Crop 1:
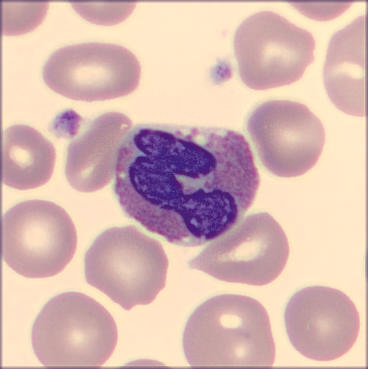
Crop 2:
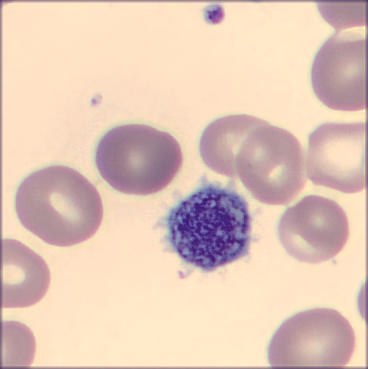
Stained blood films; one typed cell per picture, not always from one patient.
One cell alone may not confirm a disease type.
Crop 1: eosinophil
Crop 2: giant platelet